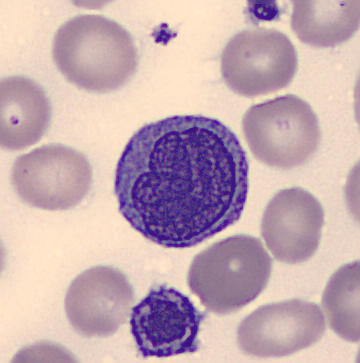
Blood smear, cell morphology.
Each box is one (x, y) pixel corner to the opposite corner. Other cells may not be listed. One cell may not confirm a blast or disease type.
Monoblast: (113, 112) to (251, 249)